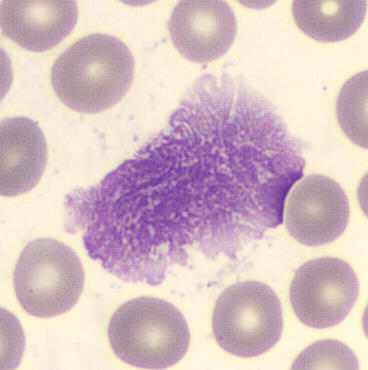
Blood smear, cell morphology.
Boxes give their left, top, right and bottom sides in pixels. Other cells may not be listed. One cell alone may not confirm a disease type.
Lysed cell: left=68, top=72, right=308, bottom=302